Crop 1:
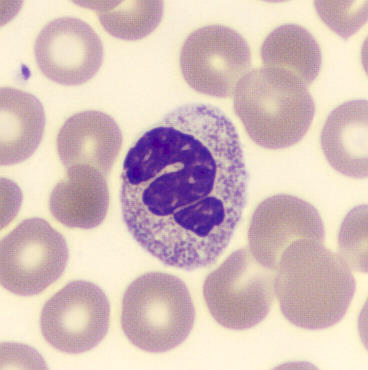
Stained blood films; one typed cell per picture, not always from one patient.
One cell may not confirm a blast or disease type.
Neutrophil.
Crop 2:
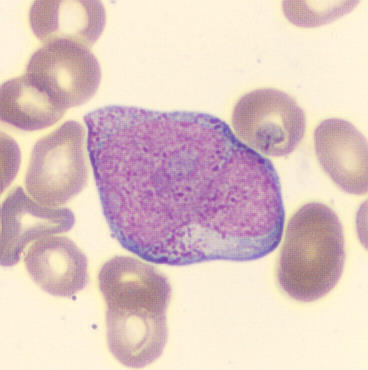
Acute promyelocytic leukemia (AML-M3) cell.
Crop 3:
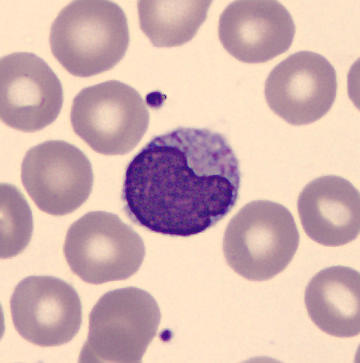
Large granular lymphocyte.
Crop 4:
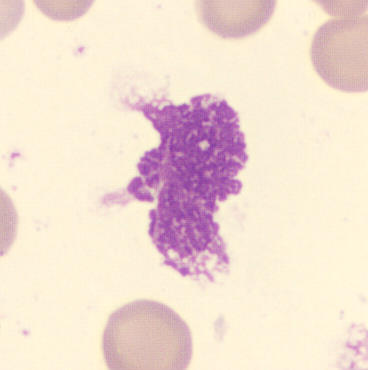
Lysed cell.